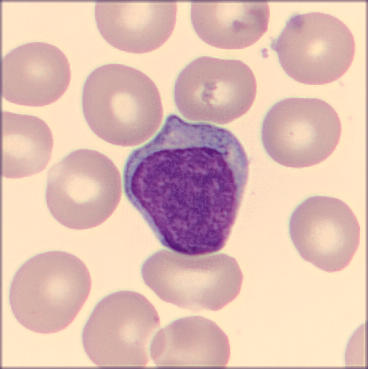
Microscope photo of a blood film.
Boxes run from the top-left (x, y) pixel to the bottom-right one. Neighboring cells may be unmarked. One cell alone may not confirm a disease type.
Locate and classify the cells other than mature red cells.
Lymphocyte: (123, 115) to (250, 258)